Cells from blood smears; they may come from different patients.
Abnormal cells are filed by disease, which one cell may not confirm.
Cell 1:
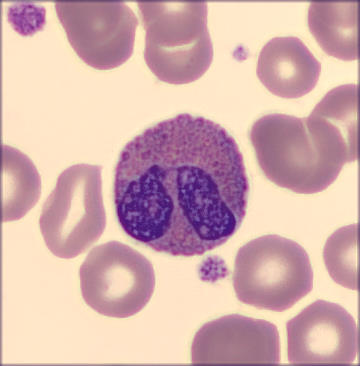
Eosinophil.
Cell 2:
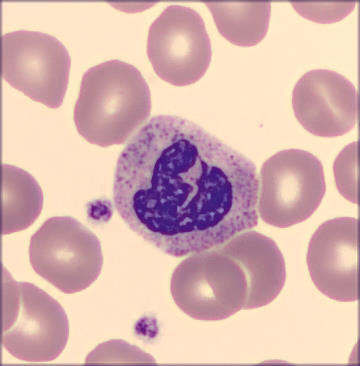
Neutrophil.
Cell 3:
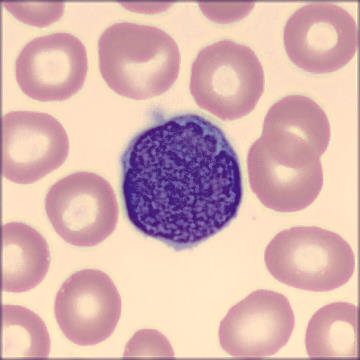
Undifferentiated blast.